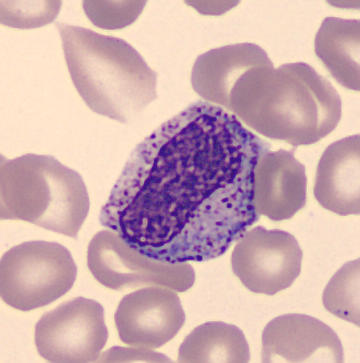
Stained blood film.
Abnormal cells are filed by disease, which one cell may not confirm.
Metamyelocyte.